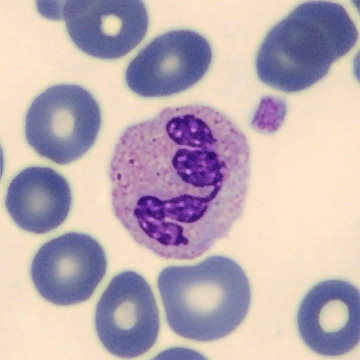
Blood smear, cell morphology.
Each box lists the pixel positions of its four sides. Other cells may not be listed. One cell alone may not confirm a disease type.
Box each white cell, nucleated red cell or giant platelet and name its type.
Neutrophil: left=106, top=103, right=253, bottom=262